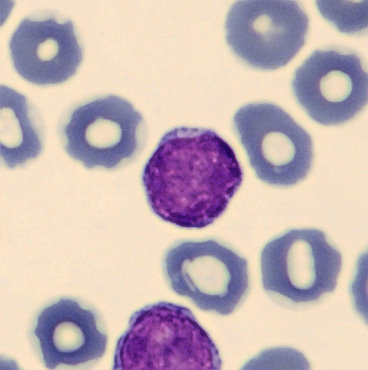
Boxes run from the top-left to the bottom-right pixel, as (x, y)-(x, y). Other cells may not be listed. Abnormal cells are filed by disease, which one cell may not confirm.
Microscope photo of a blood film.
Chronic lymphocytic leukemia cell: (141, 123)-(241, 229)